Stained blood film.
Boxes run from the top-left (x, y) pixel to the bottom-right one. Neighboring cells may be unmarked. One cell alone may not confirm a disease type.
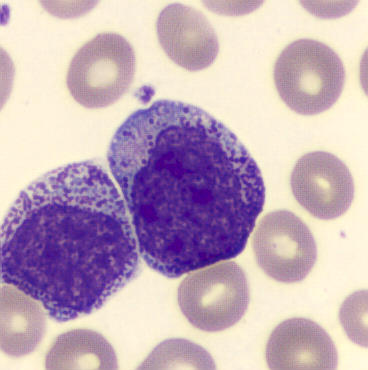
Myelocyte: (0, 157) to (143, 325)
Promyelocyte: (105, 96) to (269, 279)